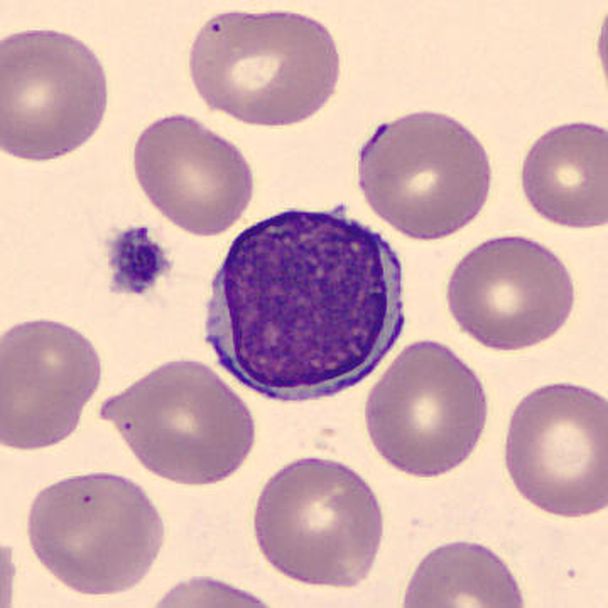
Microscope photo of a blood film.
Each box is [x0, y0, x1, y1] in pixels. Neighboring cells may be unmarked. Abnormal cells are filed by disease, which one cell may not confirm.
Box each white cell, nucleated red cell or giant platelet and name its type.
Marginal zone lymphoma cell: [206, 206, 406, 401]